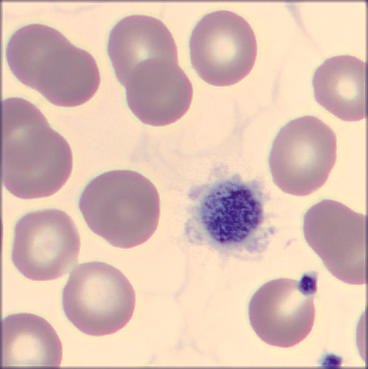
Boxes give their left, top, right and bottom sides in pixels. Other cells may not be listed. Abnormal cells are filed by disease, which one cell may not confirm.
Peripheral blood smear.
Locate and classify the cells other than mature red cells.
Giant platelet: left=185, top=174, right=268, bottom=259